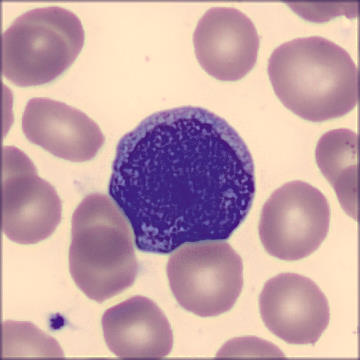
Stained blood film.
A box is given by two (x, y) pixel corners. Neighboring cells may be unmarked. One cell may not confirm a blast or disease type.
Acute promyelocytic leukemia (AML-M3) cell: (107, 103)-(257, 254)